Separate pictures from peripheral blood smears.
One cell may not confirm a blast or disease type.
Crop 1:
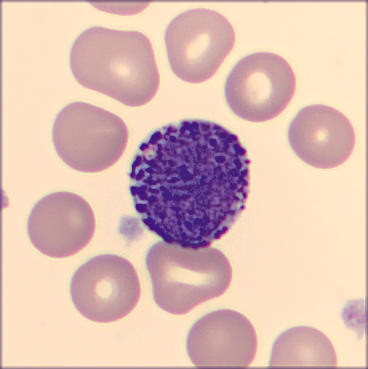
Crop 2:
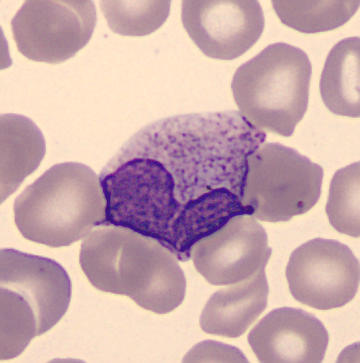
Crop 1: basophil
Crop 2: metamyelocyte